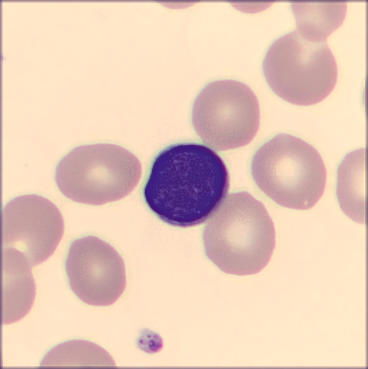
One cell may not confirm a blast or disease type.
Peripheral blood smear.
Chronic lymphocytic leukemia cell.